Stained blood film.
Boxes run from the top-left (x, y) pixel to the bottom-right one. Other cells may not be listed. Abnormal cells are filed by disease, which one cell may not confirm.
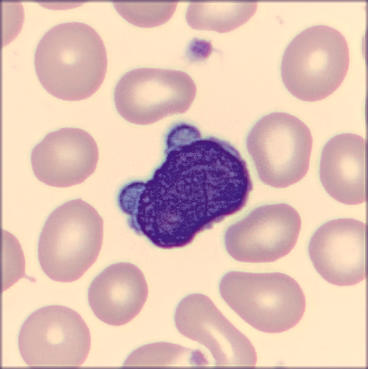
Sézary cell: (116, 121) to (252, 249)